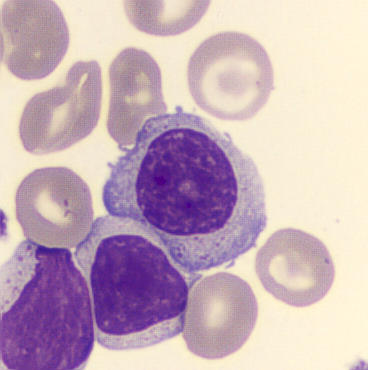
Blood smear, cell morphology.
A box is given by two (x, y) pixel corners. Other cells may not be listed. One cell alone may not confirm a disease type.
Large granular lymphocyte: (0, 211)-(85, 370)
Lymphocyte: (88, 231)-(187, 337)
Hyperbasophilic/activated lymphocyte: (95, 104)-(255, 261)
3 cells are marked: large granular lymphocyte (1), lymphocyte (1) and hyperbasophilic/activated lymphocyte (1).